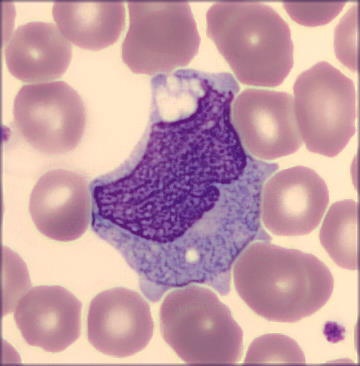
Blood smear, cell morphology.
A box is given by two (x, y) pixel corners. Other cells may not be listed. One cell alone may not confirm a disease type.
(88, 66)-(263, 304): monocyte